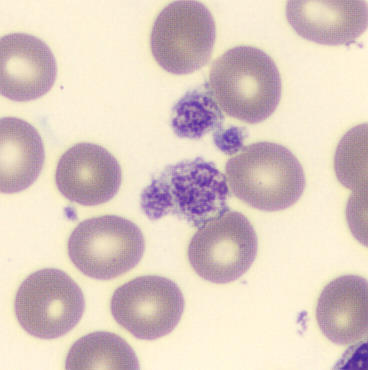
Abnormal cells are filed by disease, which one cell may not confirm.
Stained blood film.
This is a giant platelet.